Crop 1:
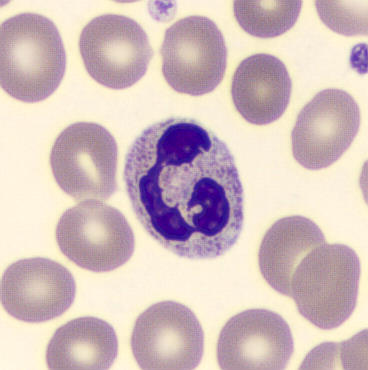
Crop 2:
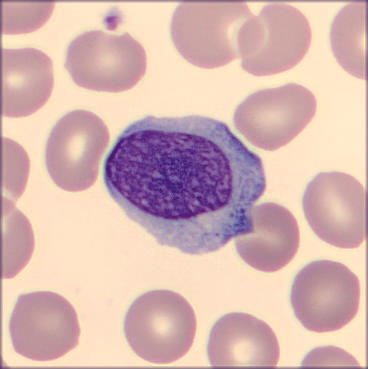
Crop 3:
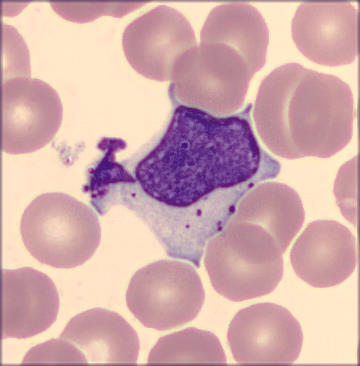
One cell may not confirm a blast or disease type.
Cells from blood smears; they may come from different patients.
Crop 1: neutrophil
Crop 2: hyperbasophilic/activated lymphocyte
Crop 3: large granular lymphocyte